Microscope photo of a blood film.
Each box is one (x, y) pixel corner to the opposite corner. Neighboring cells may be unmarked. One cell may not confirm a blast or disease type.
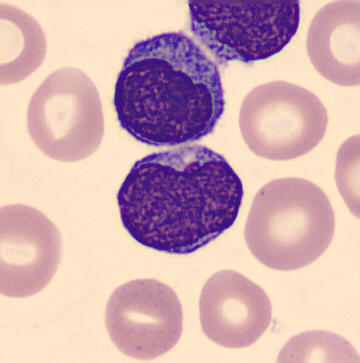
(112, 30) to (225, 147): marginal zone lymphoma cell
(116, 141) to (243, 256): marginal zone lymphoma cell